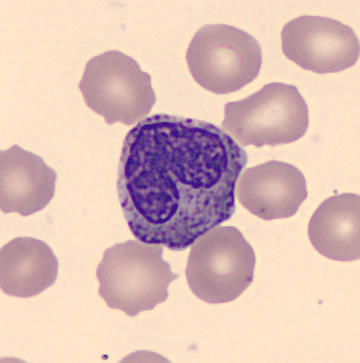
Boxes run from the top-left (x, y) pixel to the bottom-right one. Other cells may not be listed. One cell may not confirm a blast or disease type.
Stained blood film.
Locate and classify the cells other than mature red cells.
Metamyelocyte: (114, 109) to (245, 253)